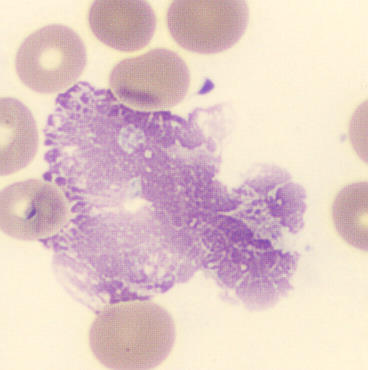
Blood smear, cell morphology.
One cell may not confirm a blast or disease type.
This is a lysed cell.